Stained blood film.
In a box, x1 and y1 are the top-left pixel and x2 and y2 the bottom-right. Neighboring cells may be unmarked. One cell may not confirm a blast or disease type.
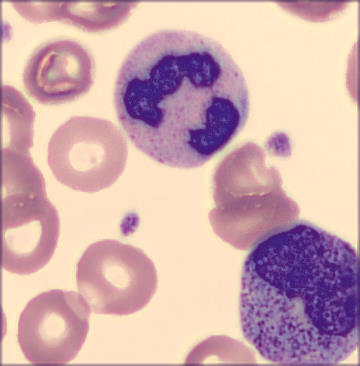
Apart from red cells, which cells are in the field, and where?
Neutrophil: x1=114 y1=26 x2=250 y2=172
Myelocyte: x1=232 y1=230 x2=360 y2=366